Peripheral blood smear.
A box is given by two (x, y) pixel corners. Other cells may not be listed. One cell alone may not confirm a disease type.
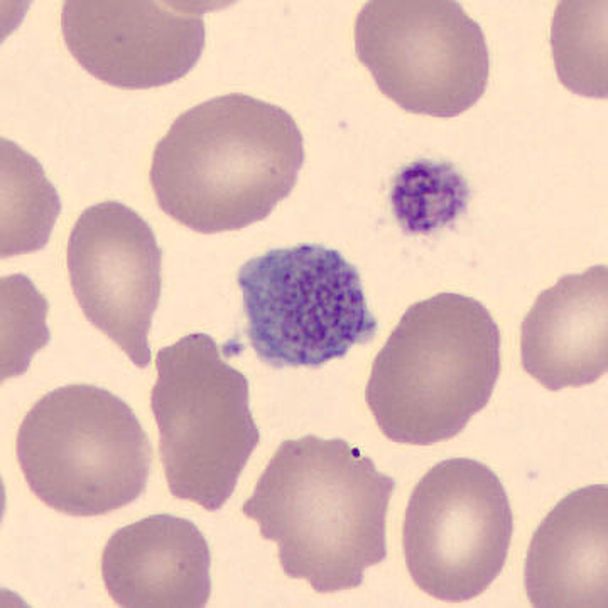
(237, 241)-(374, 368): giant platelet